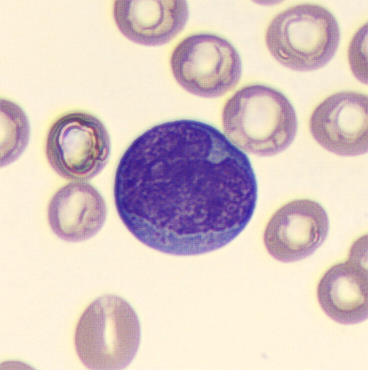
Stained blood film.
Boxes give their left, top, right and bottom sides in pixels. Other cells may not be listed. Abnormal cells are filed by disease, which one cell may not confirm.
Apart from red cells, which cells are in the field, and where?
Acute promyelocytic leukemia (AML-M3) cell: left=110, top=115, right=262, bottom=260